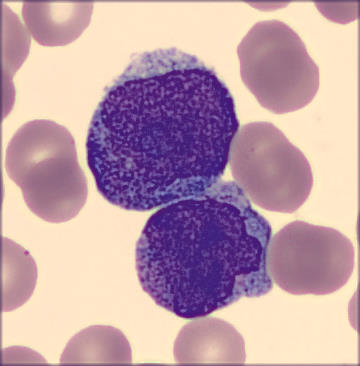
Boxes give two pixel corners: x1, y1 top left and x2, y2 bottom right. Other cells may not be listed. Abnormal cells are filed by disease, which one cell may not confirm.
Microscope photo of a blood film.
x1=83 y1=46 x2=238 y2=213: acute promyelocytic leukemia (AML-M3) cell
x1=132 y1=182 x2=274 y2=317: acute promyelocytic leukemia (AML-M3) cell